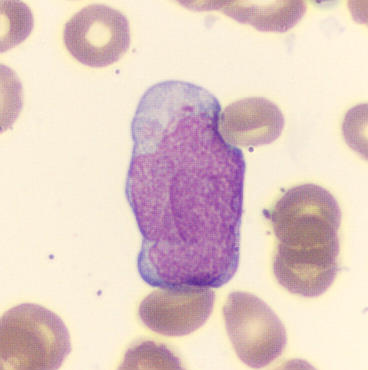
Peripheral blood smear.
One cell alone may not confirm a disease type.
Acute promyelocytic leukemia (AML-M3) cell.